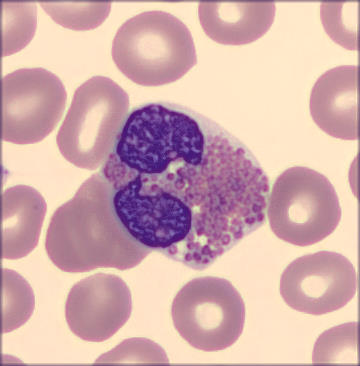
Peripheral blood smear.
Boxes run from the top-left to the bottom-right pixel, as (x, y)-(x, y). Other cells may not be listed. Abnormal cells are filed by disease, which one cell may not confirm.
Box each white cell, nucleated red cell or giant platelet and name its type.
Eosinophil: (99, 99)-(270, 271)